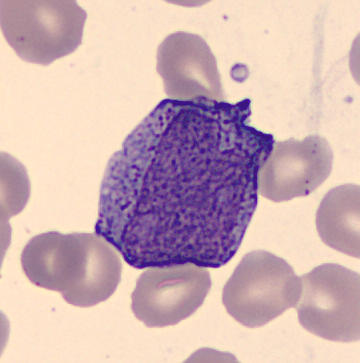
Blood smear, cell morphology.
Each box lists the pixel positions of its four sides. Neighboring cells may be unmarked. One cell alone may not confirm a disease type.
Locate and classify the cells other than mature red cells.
Acute promyelocytic leukemia (AML-M3) cell: left=91, top=93, right=273, bottom=273